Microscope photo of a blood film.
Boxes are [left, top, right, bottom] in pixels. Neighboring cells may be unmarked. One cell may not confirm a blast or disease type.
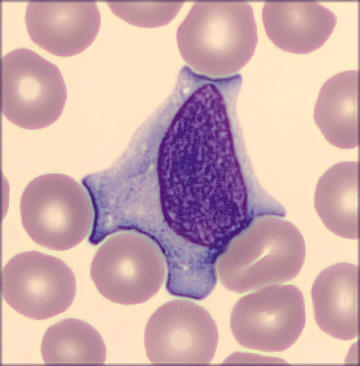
[52, 61, 227, 308]: hyperbasophilic/activated lymphocyte